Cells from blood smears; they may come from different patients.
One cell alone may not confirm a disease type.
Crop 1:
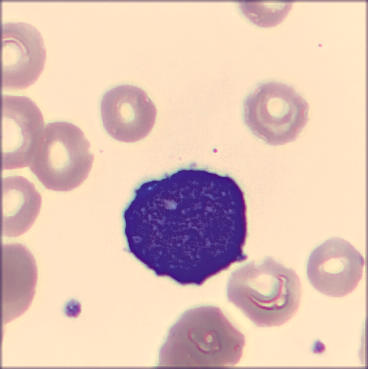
Lymphoblast.
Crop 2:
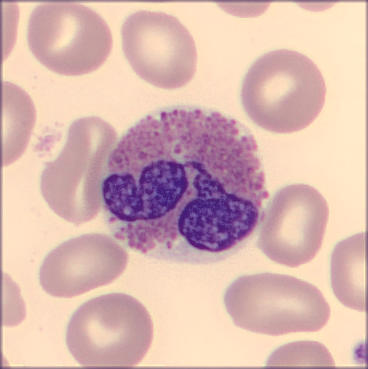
Eosinophil.